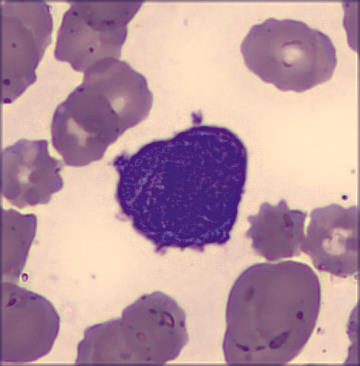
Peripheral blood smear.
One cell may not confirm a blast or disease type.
Acute promyelocytic leukemia (AML-M3) cell.